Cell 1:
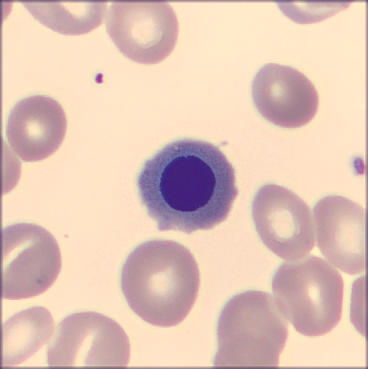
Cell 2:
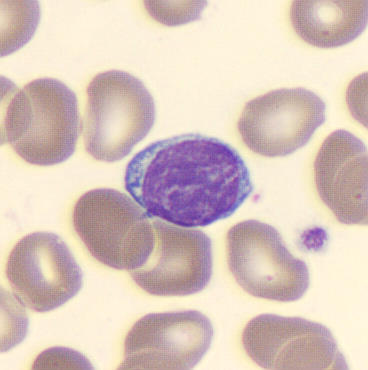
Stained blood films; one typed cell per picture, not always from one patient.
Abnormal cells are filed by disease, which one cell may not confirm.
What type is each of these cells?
Cell 1: erythroblast
Cell 2: chronic lymphocytic leukemia cell